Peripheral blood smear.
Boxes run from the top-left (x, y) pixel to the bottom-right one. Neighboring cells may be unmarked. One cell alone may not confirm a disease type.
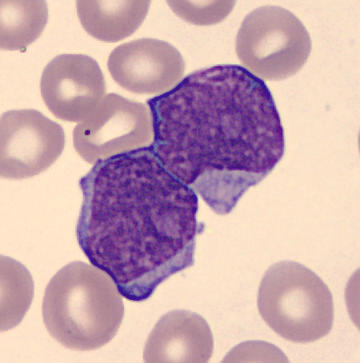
Lymphoblast: (74, 147) to (197, 301)
Lymphoblast: (144, 63) to (287, 214)